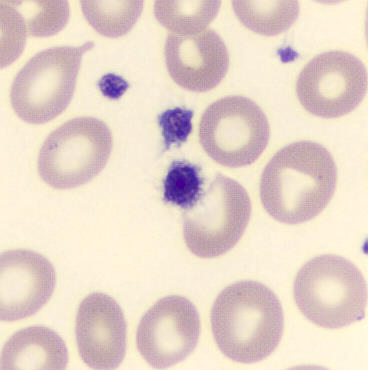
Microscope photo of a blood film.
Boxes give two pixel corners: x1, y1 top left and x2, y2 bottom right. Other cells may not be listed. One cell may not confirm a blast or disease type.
x1=145 y1=157 x2=218 y2=215: giant platelet